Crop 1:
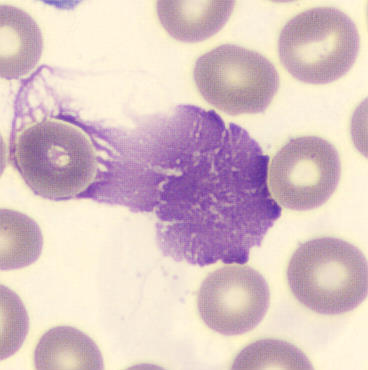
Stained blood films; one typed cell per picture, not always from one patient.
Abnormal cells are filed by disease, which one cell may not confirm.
Lysed cell.
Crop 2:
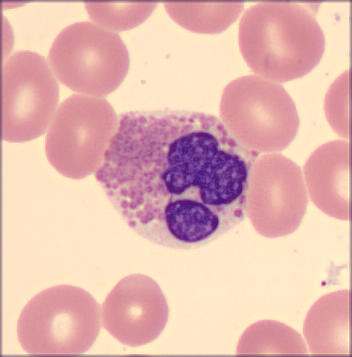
Eosinophil.